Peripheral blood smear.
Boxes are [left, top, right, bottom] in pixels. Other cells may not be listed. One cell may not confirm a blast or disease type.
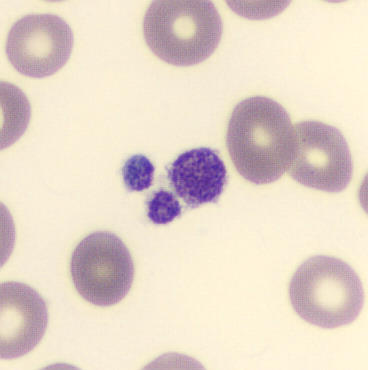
[165, 145, 229, 209]: giant platelet